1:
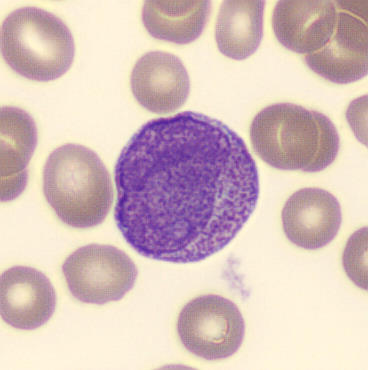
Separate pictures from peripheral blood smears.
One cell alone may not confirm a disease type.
Acute promyelocytic leukemia (AML-M3) cell.
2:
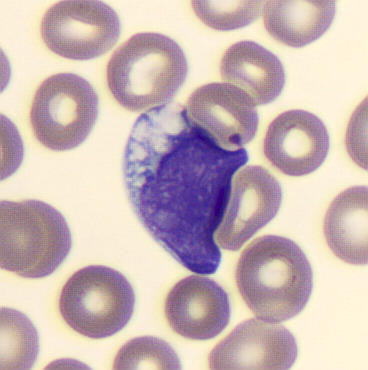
Myeloblast.
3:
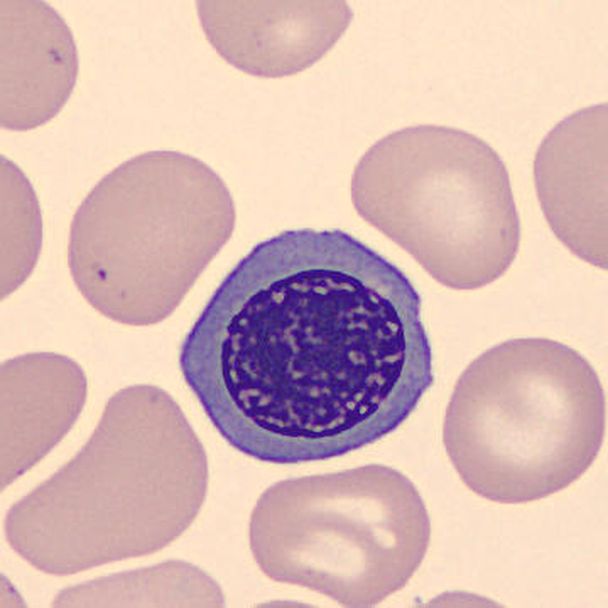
Erythroblast.